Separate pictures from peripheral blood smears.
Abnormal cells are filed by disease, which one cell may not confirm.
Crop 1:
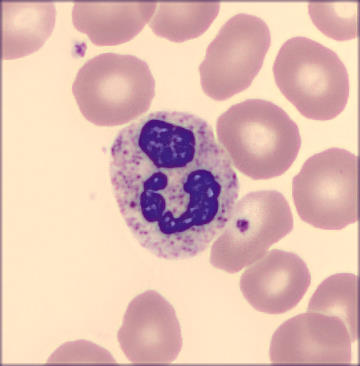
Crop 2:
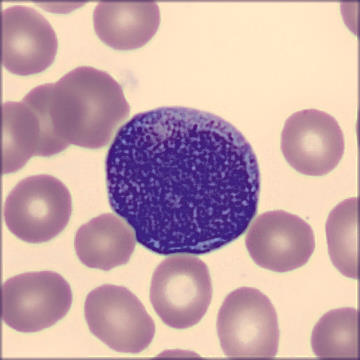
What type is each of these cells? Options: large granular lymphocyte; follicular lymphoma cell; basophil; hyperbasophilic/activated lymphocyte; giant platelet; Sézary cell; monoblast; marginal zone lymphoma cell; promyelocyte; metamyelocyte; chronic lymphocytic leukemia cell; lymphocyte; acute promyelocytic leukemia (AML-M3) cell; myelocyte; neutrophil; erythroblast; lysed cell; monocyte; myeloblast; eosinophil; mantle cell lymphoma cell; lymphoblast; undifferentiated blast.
Crop 1: neutrophil
Crop 2: acute promyelocytic leukemia (AML-M3) cell